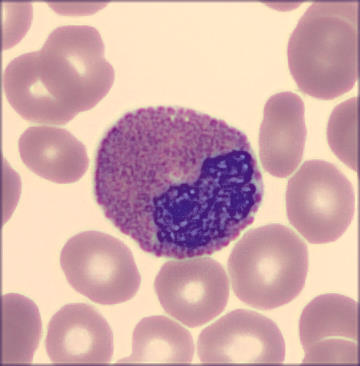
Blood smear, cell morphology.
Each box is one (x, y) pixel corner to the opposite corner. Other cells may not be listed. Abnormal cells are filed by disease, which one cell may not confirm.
(92, 102) to (263, 260): eosinophil